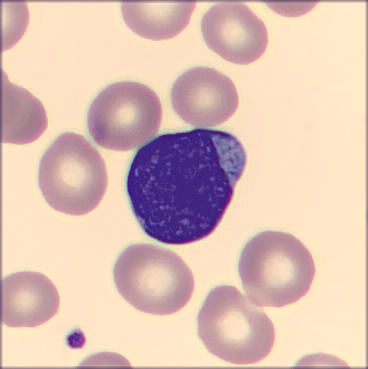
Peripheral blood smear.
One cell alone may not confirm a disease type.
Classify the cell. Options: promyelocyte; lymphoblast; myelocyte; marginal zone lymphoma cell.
Lymphoblast.